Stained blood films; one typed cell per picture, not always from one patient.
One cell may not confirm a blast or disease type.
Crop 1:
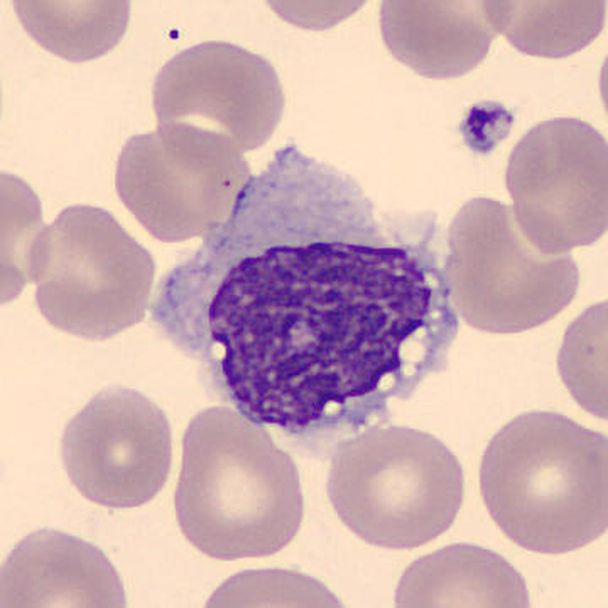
Monocyte.
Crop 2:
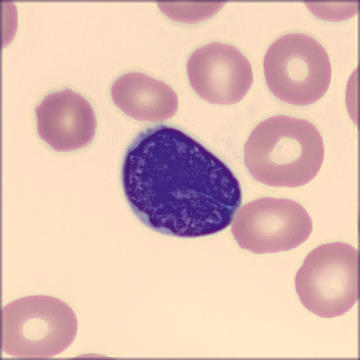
Undifferentiated blast.
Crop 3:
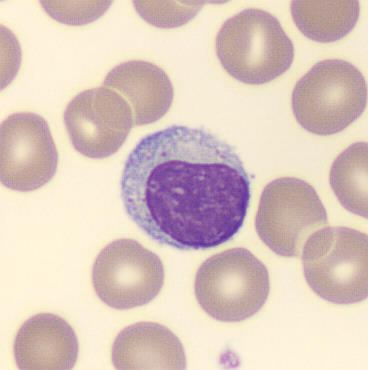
Large granular lymphocyte.